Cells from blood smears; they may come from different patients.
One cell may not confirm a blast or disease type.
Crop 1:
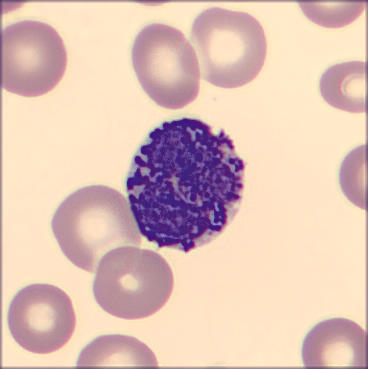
Basophil.
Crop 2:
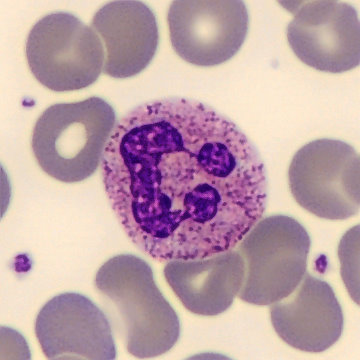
Neutrophil.
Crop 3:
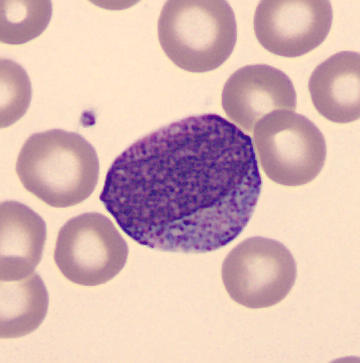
Promyelocyte.